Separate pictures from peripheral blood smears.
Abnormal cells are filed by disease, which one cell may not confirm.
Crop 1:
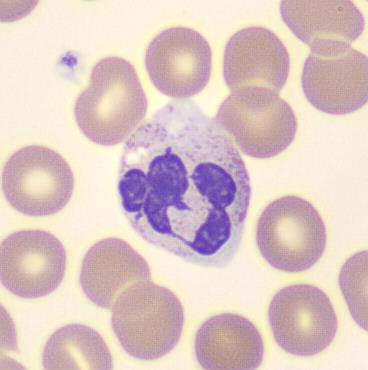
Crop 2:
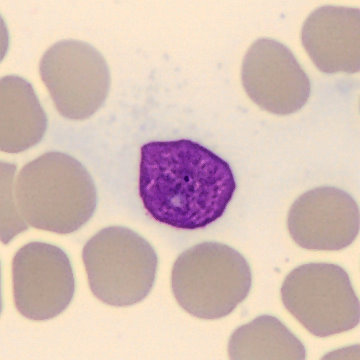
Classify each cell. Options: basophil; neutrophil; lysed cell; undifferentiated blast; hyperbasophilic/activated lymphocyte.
Crop 1: neutrophil
Crop 2: lysed cell